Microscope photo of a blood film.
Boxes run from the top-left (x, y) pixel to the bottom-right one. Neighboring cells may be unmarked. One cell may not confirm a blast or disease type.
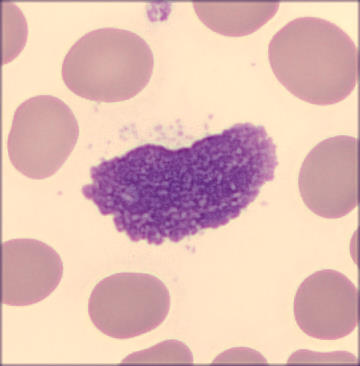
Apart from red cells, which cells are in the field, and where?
Lysed cell: (82, 115) to (275, 248)